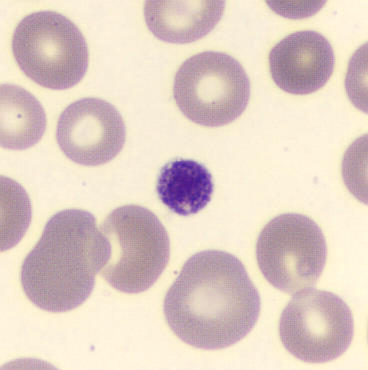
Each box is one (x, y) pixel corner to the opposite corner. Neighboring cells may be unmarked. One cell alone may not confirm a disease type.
Stained blood film.
Giant platelet: (155, 157) to (216, 216)